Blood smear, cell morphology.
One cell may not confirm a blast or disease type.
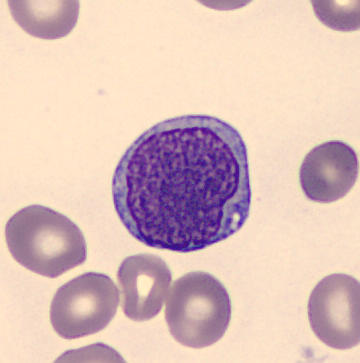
Lymphoblast.